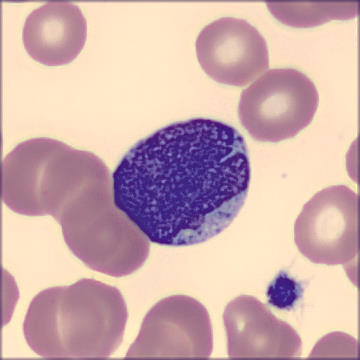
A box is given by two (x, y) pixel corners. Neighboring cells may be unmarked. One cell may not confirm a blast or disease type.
Microscope photo of a blood film.
Myeloblast: (112, 115)-(253, 248)